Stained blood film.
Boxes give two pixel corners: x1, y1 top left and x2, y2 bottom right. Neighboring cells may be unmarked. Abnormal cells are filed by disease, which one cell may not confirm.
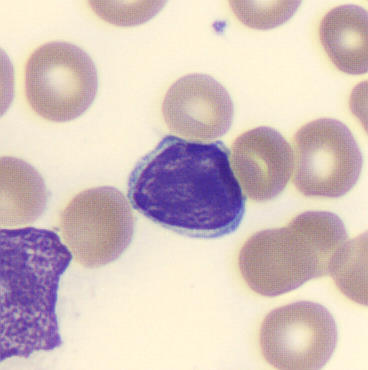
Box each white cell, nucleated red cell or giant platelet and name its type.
Chronic lymphocytic leukemia cell: x1=0 y1=226 x2=71 y2=368
Chronic lymphocytic leukemia cell: x1=126 y1=132 x2=247 y2=242